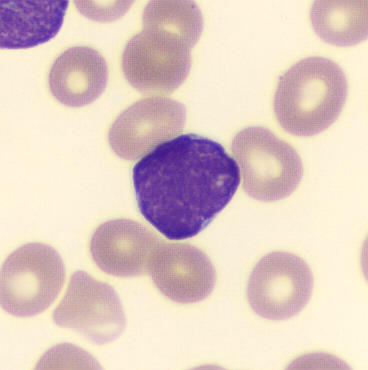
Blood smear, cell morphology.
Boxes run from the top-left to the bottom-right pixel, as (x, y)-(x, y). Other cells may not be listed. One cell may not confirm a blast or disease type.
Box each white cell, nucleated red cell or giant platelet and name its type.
Mantle cell lymphoma cell: (0, 0)-(72, 51)
Mantle cell lymphoma cell: (130, 130)-(241, 240)